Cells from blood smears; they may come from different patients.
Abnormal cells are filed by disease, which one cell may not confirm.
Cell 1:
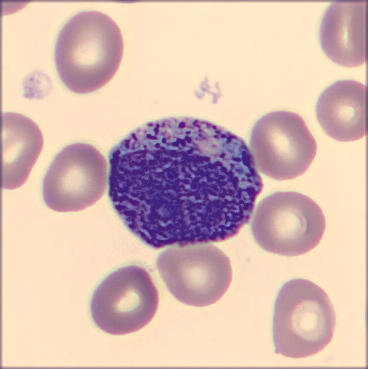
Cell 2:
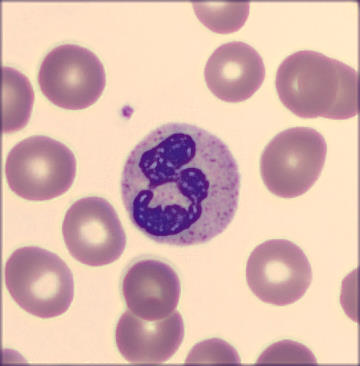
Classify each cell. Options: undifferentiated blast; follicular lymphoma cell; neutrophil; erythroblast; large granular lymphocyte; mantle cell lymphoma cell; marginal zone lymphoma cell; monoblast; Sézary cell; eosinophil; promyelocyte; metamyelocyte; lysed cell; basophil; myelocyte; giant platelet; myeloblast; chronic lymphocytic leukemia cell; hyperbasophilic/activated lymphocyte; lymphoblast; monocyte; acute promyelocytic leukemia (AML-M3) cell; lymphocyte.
Cell 1: promyelocyte
Cell 2: neutrophil